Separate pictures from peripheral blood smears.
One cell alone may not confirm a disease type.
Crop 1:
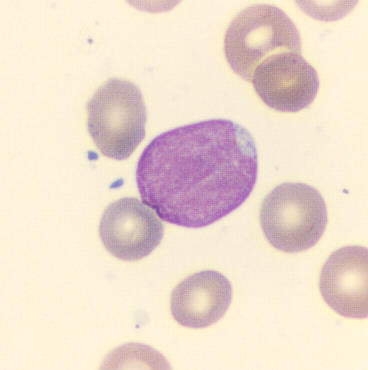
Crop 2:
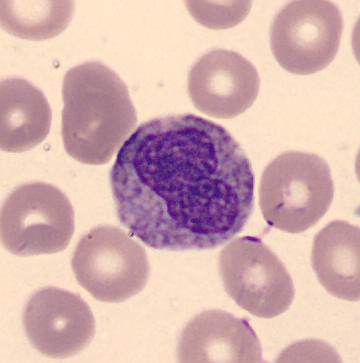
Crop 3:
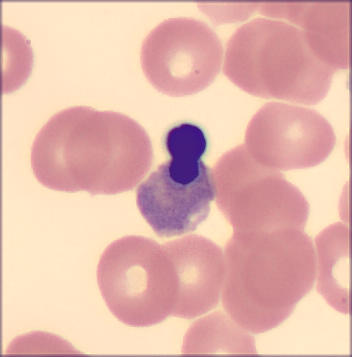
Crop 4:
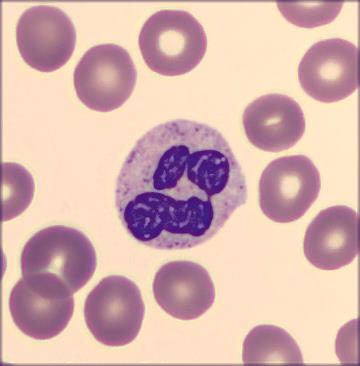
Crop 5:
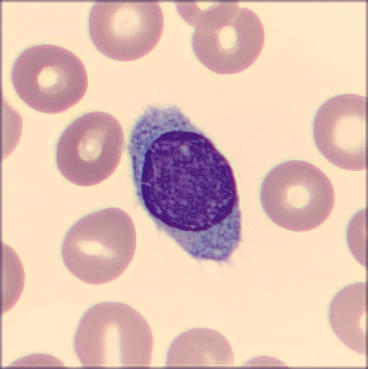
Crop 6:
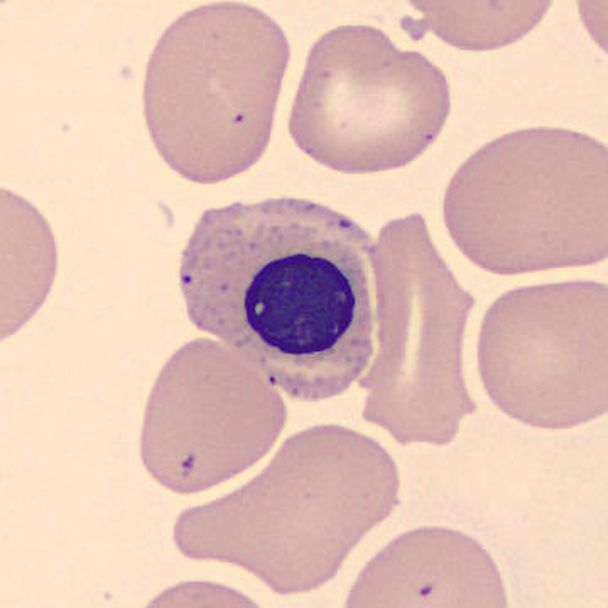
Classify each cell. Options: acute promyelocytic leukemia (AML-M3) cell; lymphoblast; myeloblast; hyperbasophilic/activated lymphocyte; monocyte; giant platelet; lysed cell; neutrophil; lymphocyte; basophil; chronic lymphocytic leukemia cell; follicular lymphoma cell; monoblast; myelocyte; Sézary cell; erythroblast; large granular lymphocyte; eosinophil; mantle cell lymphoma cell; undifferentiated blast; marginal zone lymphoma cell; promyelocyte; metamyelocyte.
Crop 1: lymphoblast
Crop 2: metamyelocyte
Crop 3: neutrophil
Crop 4: neutrophil
Crop 5: marginal zone lymphoma cell
Crop 6: erythroblast